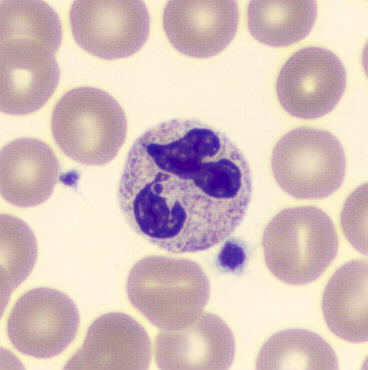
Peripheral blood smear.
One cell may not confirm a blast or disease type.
Neutrophil.